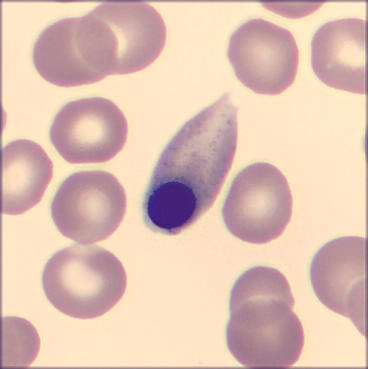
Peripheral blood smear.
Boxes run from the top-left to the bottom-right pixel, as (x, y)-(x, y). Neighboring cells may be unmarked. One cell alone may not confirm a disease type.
Erythroblast: (140, 97)-(238, 234)